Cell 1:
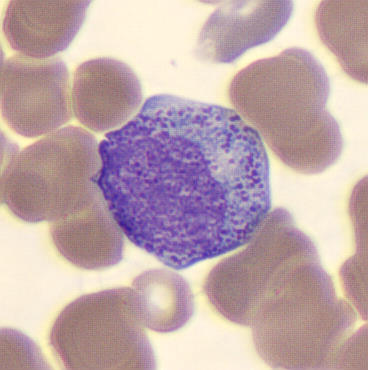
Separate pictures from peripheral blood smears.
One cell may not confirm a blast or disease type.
Promyelocyte.
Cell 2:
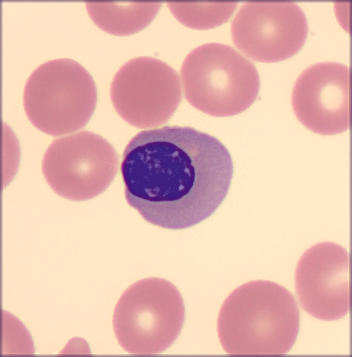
Erythroblast.